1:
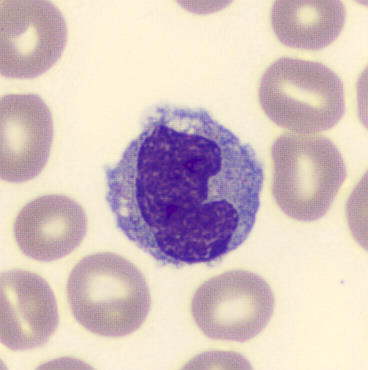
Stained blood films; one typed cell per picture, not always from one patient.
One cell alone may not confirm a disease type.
Monocyte.
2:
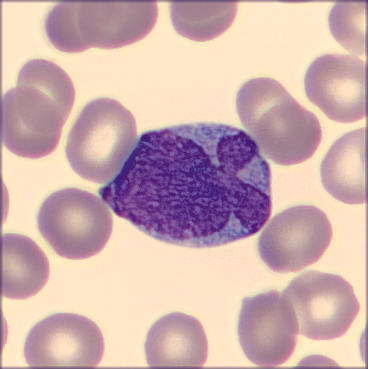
Acute promyelocytic leukemia (AML-M3) cell.
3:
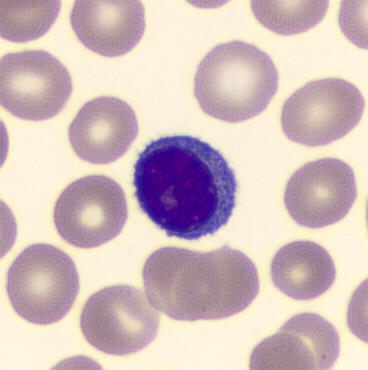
Lymphocyte.